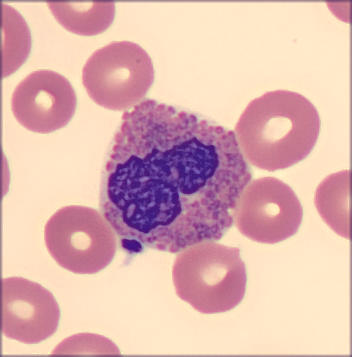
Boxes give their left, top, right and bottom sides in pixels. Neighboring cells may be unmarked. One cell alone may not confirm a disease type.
Stained blood film.
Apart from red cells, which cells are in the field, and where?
Eosinophil: left=98, top=97, right=249, bottom=255